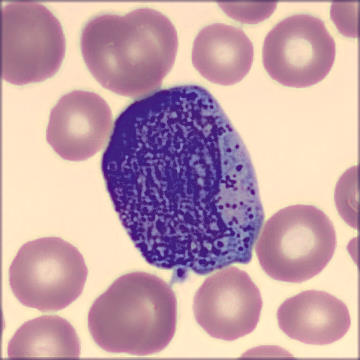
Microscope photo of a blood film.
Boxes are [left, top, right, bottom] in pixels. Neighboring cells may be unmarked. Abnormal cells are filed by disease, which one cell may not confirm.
Promyelocyte: [101, 83, 263, 278]